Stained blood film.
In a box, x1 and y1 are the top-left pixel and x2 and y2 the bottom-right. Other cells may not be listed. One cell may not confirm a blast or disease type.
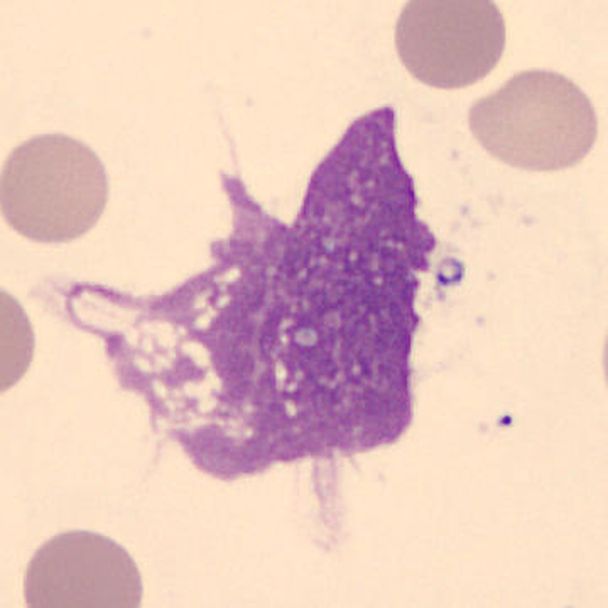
Lysed cell: x1=114 y1=112 x2=426 y2=483